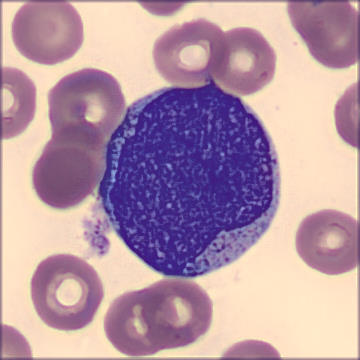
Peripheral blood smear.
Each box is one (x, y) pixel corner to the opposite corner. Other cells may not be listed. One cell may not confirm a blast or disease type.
Acute promyelocytic leukemia (AML-M3) cell: (98, 82) to (282, 279)